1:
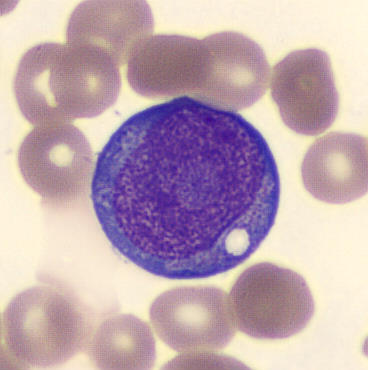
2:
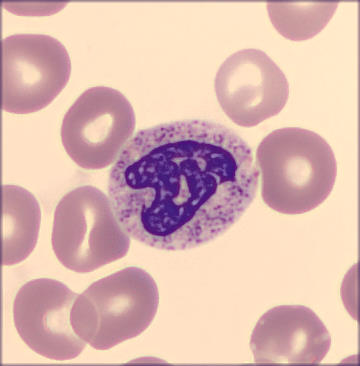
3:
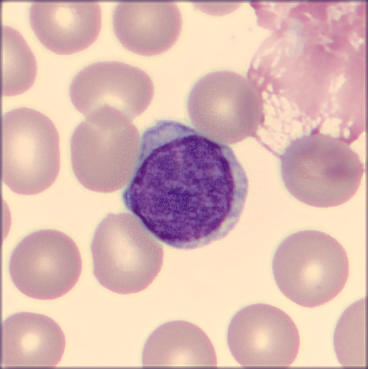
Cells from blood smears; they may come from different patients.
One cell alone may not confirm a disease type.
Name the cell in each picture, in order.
1: monoblast
2: neutrophil
3: chronic lymphocytic leukemia cell